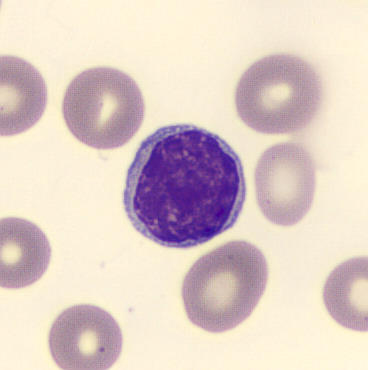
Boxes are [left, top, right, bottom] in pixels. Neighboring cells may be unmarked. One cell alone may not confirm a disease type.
Stained blood film.
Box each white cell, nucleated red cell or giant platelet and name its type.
Chronic lymphocytic leukemia cell: [122, 122, 248, 250]